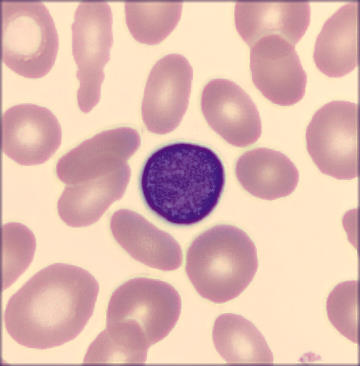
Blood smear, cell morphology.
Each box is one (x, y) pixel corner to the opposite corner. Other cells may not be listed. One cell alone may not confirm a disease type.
(136, 139) to (227, 225): lymphoblast